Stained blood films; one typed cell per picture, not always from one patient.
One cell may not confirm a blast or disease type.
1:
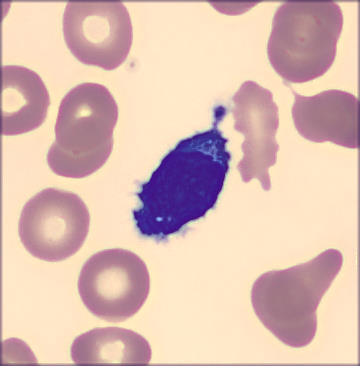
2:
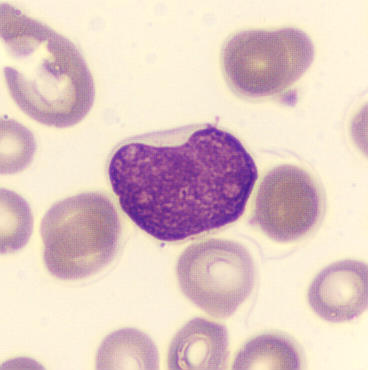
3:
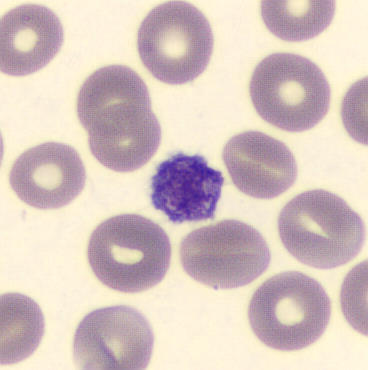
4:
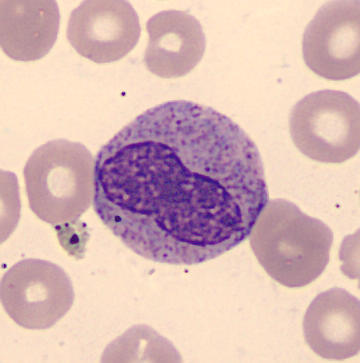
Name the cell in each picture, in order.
1: lymphocyte
2: lymphoblast
3: giant platelet
4: metamyelocyte